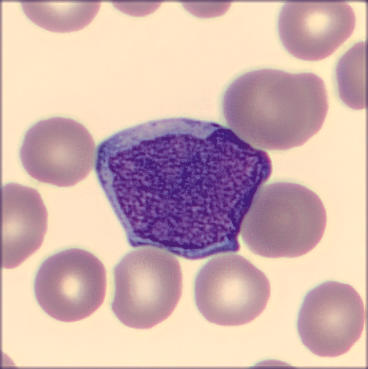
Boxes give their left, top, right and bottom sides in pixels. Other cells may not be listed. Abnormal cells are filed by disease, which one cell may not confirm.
Blood smear, cell morphology.
left=92, top=114, right=270, bottom=261: myeloblast